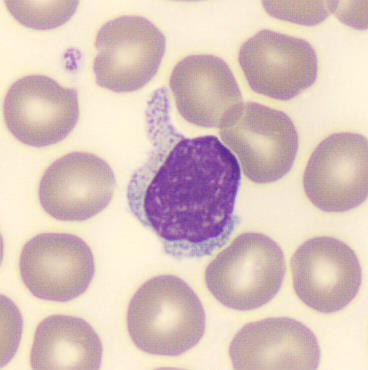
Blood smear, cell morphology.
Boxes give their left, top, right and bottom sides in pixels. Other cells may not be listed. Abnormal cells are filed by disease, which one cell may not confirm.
left=127, top=133, right=243, bottom=259: large granular lymphocyte